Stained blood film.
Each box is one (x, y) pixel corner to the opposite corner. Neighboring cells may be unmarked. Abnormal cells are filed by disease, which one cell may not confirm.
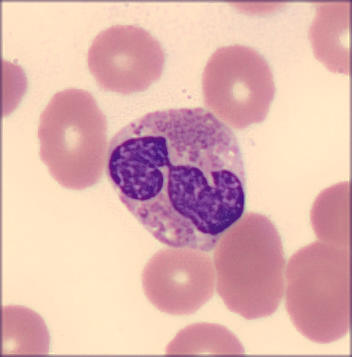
(107, 105) to (248, 253): eosinophil